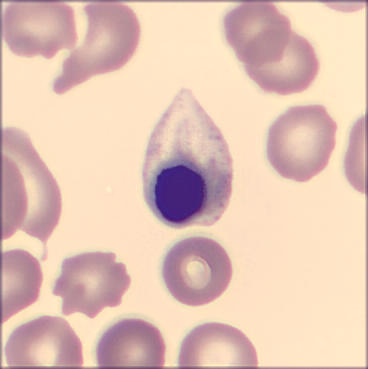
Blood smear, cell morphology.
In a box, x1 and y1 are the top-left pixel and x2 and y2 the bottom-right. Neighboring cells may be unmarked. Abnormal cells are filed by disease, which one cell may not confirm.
Erythroblast: x1=141 y1=91 x2=234 y2=229